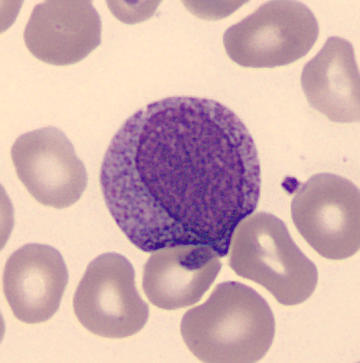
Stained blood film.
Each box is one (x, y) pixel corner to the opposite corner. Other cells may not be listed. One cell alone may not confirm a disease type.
(98, 94) to (262, 259): promyelocyte